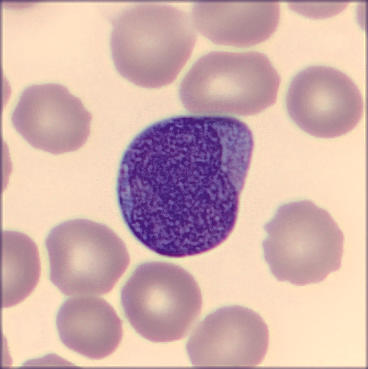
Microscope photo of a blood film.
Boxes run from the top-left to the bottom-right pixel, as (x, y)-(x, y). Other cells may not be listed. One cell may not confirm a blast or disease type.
Myeloblast: (113, 115)-(254, 260)